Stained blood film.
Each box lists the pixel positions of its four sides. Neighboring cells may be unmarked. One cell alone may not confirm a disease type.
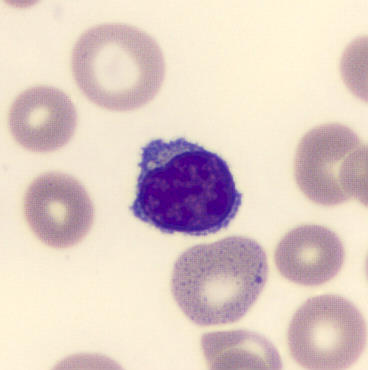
Lymphocyte: left=129, top=135, right=242, bottom=239